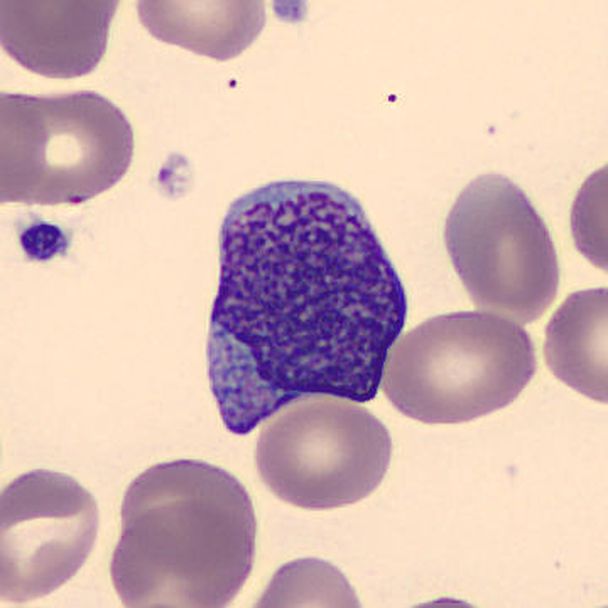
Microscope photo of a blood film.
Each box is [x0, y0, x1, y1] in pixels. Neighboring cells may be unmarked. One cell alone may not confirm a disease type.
Myeloblast: [203, 177, 411, 436]